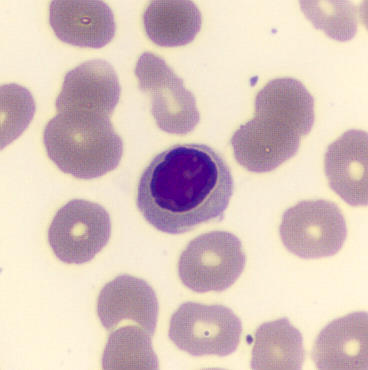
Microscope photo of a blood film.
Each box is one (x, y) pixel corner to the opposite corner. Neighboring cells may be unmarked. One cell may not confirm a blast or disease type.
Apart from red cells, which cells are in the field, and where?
Erythroblast: (135, 139) to (234, 235)